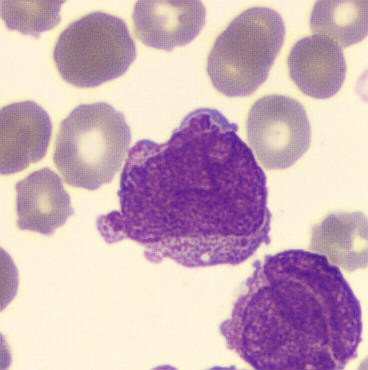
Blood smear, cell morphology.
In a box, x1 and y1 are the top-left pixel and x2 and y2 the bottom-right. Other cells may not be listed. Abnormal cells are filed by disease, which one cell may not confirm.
x1=115 y1=105 x2=273 y2=272: acute promyelocytic leukemia (AML-M3) cell
x1=217 y1=247 x2=363 y2=370: acute promyelocytic leukemia (AML-M3) cell